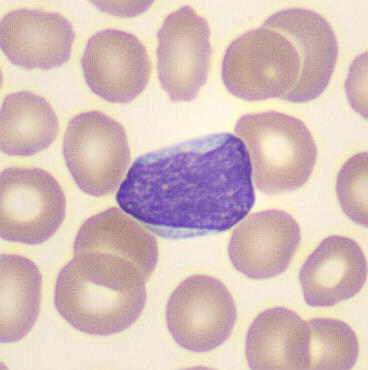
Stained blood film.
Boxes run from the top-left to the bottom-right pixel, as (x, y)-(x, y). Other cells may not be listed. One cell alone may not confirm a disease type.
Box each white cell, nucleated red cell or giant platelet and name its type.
Undifferentiated blast: (115, 126)-(259, 242)